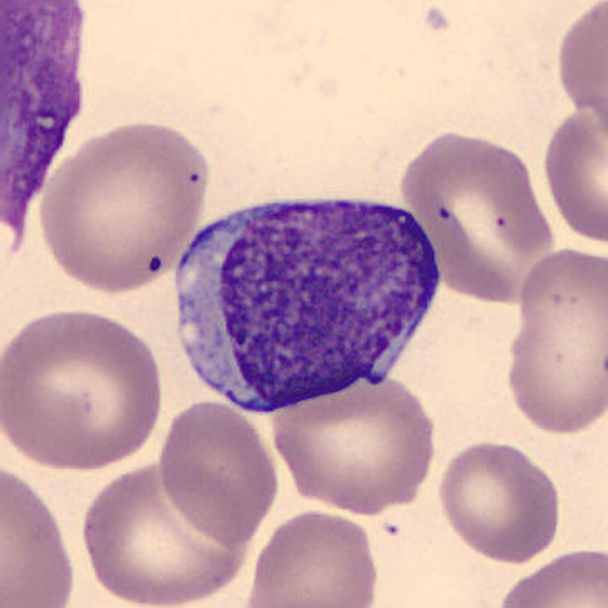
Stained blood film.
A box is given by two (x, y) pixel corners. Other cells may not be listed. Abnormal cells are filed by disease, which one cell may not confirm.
(176, 193)-(441, 418): myeloblast